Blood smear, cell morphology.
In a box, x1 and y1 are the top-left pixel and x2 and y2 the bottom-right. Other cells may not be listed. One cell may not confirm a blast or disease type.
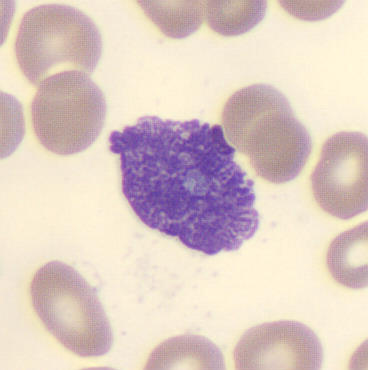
Lysed cell: x1=106 y1=109 x2=260 y2=258